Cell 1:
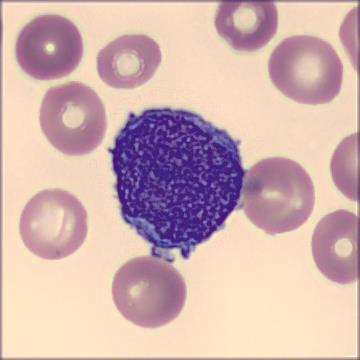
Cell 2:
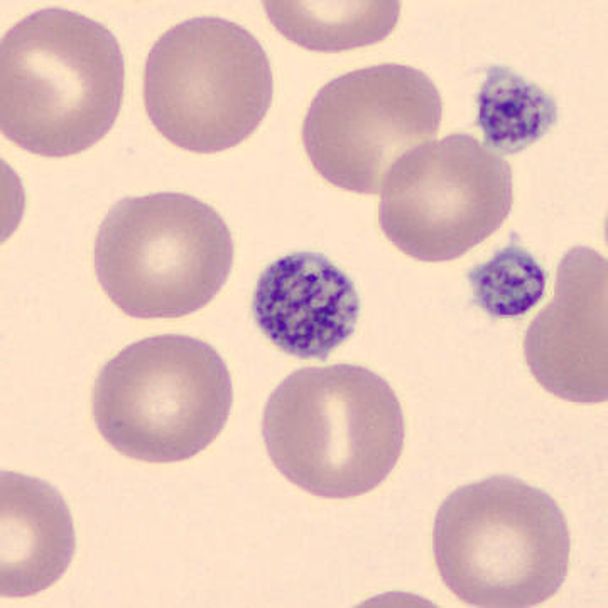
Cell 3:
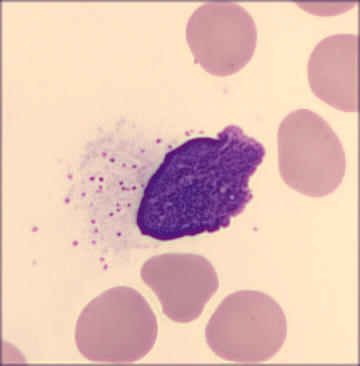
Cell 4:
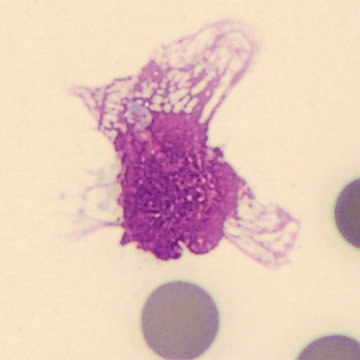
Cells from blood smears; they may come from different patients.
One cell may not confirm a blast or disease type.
Cell 1: undifferentiated blast
Cell 2: giant platelet
Cell 3: lysed cell
Cell 4: lysed cell